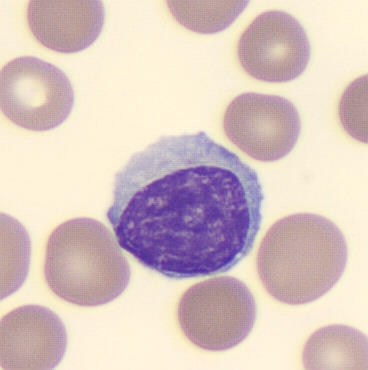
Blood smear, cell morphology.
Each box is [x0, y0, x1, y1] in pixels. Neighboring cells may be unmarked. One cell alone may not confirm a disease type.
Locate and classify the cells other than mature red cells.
Chronic lymphocytic leukemia cell: [106, 128, 266, 282]